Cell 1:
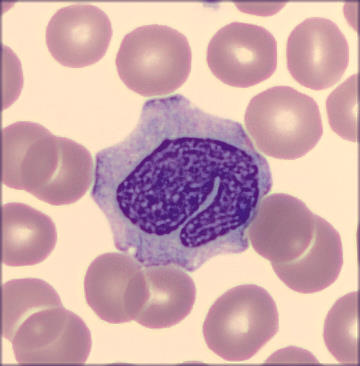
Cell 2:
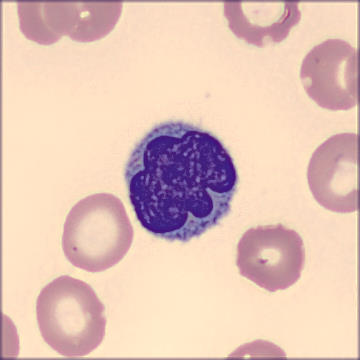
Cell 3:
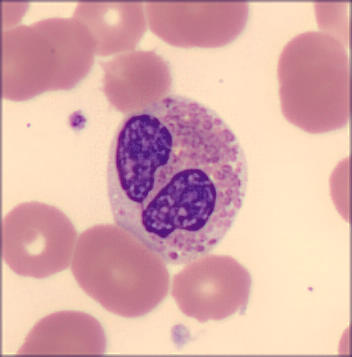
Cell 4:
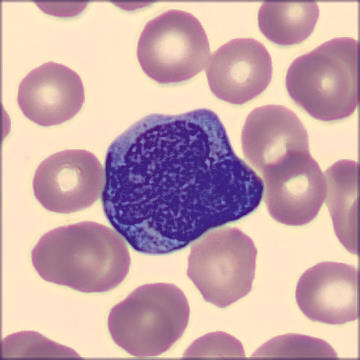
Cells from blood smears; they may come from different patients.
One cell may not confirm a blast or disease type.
Cell 1: monocyte
Cell 2: large granular lymphocyte
Cell 3: eosinophil
Cell 4: acute promyelocytic leukemia (AML-M3) cell